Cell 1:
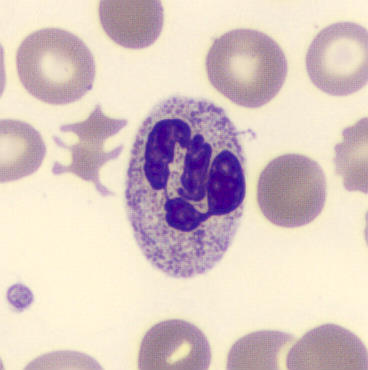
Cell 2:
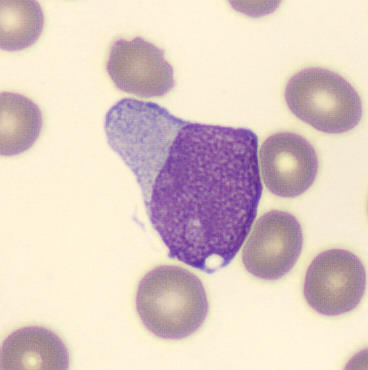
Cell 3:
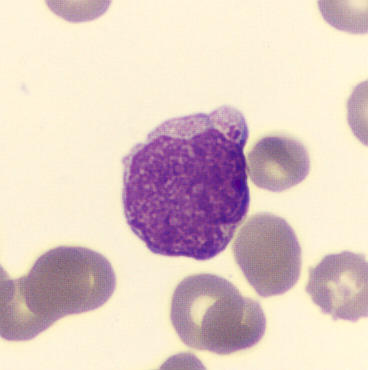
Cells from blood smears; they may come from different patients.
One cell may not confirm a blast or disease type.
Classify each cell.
Cell 1: neutrophil
Cell 2: undifferentiated blast
Cell 3: acute promyelocytic leukemia (AML-M3) cell